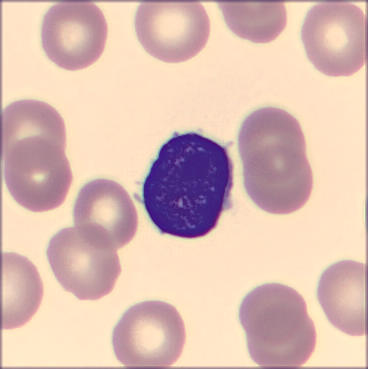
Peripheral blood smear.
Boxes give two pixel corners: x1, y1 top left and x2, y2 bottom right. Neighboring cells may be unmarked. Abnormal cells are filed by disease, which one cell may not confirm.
Lymphoblast: x1=140 y1=128 x2=234 y2=240